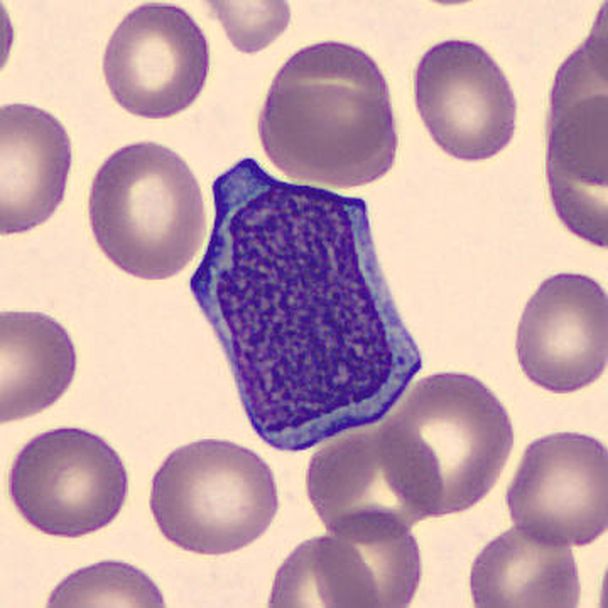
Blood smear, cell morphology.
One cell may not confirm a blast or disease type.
Undifferentiated blast.